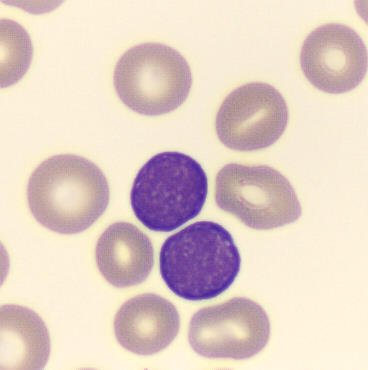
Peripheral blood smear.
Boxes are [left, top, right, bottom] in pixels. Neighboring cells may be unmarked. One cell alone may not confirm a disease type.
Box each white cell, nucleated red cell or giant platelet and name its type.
Follicular lymphoma cell: [127, 148, 209, 232]
Follicular lymphoma cell: [156, 218, 244, 301]